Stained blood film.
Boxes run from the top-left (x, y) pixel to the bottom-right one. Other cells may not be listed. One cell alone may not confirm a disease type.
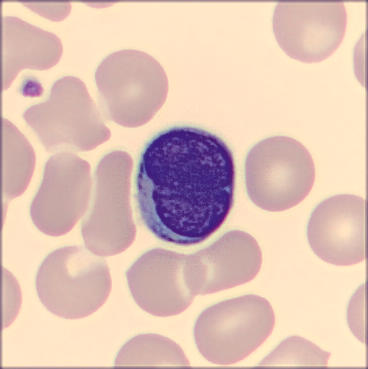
(133, 122) to (237, 247): Sézary cell